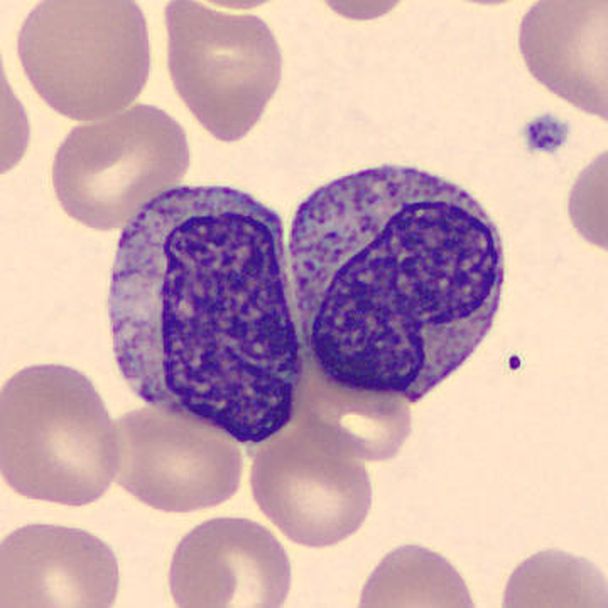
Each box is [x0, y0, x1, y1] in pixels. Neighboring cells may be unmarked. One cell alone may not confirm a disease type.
Microscope photo of a blood film.
Metamyelocyte: [104, 180, 305, 443]
Metamyelocyte: [285, 163, 508, 454]